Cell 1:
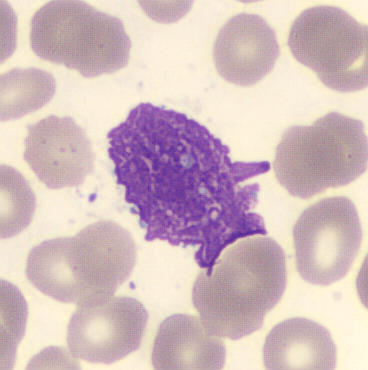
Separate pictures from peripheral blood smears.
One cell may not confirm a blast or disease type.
Lysed cell.
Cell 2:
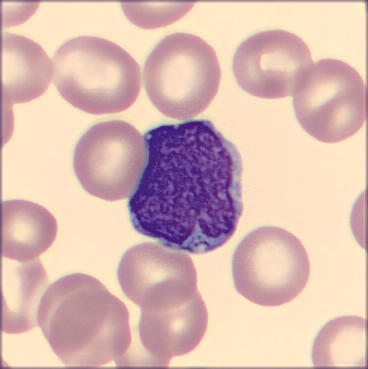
Lymphoblast.
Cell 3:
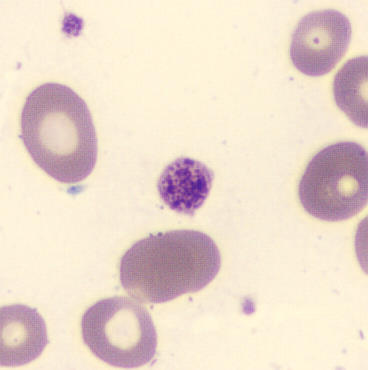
Giant platelet.
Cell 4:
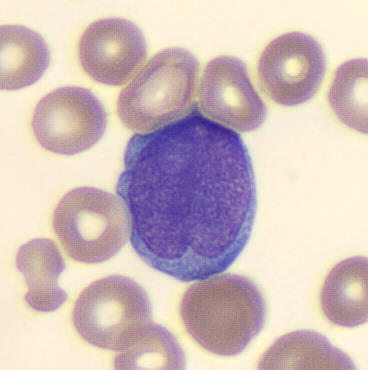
Myeloblast.
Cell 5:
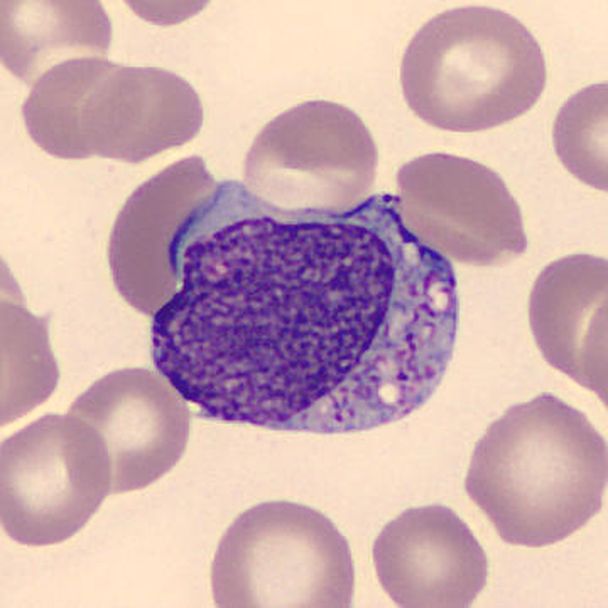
Myeloblast.
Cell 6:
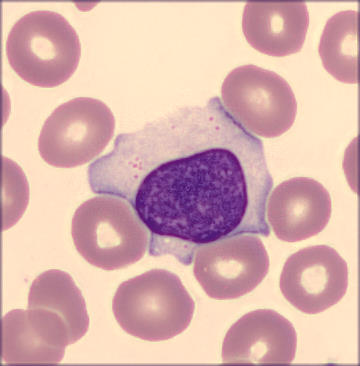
Large granular lymphocyte.